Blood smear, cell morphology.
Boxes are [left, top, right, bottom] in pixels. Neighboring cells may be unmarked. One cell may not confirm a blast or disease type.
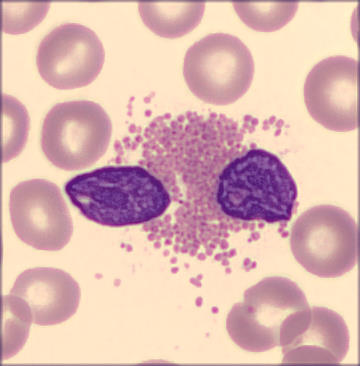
Eosinophil: [69, 109, 295, 310]